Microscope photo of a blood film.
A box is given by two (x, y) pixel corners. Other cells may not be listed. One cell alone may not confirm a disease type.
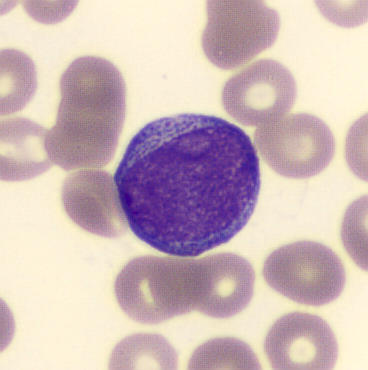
(112, 108)-(264, 257): myeloblast